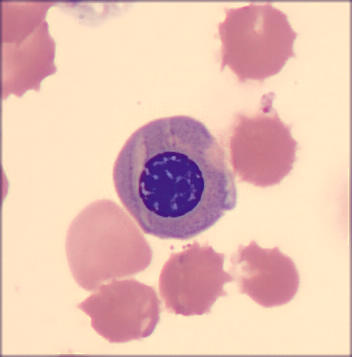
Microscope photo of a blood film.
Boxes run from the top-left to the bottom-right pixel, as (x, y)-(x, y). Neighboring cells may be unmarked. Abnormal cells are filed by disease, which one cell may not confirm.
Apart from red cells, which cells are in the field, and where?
Erythroblast: (101, 83)-(252, 252)